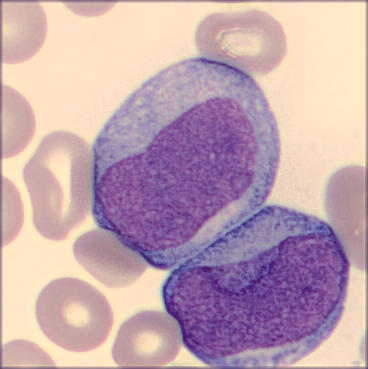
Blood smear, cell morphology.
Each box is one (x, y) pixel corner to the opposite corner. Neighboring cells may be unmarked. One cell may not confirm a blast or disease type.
Monoblast: (89, 54) to (278, 269)
Monoblast: (158, 204) to (350, 368)